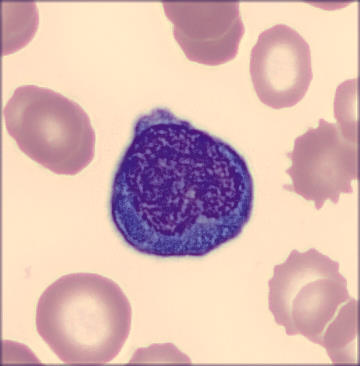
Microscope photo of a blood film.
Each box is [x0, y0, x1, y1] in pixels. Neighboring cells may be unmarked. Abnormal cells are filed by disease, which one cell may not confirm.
[106, 106, 256, 260]: hyperbasophilic/activated lymphocyte